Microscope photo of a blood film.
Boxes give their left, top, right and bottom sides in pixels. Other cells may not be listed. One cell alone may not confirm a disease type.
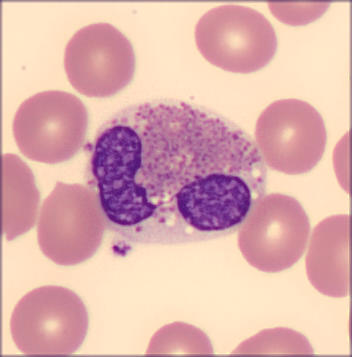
Eosinophil: left=86, top=95, right=264, bottom=247